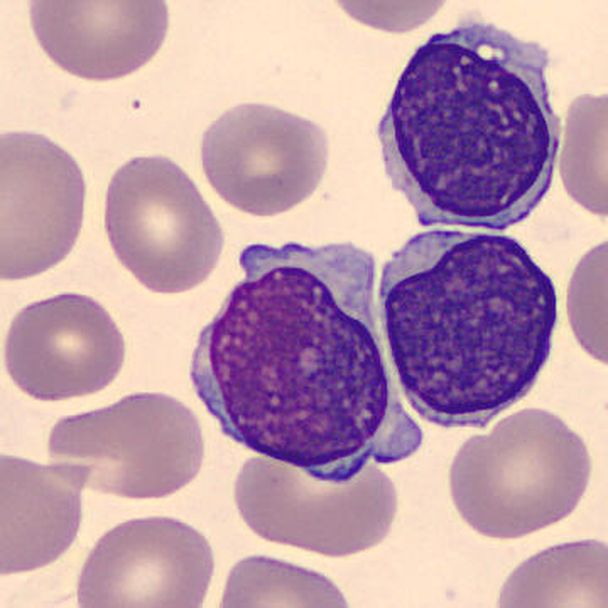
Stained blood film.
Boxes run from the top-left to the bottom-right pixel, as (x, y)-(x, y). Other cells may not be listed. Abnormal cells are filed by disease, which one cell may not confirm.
Marginal zone lymphoma cell: (192, 236)-(408, 475)
Marginal zone lymphoma cell: (376, 224)-(558, 428)
Marginal zone lymphoma cell: (378, 15)-(558, 237)
3 cells are marked: marginal zone lymphoma cell (3).